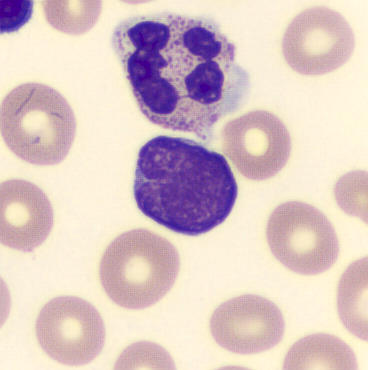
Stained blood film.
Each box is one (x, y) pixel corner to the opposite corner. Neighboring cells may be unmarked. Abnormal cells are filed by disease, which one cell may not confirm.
Neutrophil: (113, 9) to (247, 137)
Mantle cell lymphoma cell: (130, 132) to (239, 237)